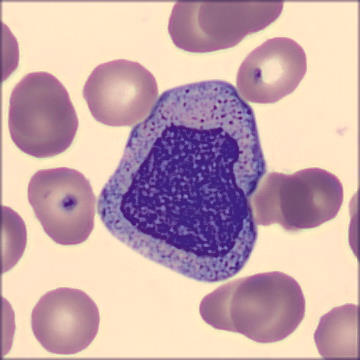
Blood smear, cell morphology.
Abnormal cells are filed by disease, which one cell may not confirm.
Acute promyelocytic leukemia (AML-M3) cell.